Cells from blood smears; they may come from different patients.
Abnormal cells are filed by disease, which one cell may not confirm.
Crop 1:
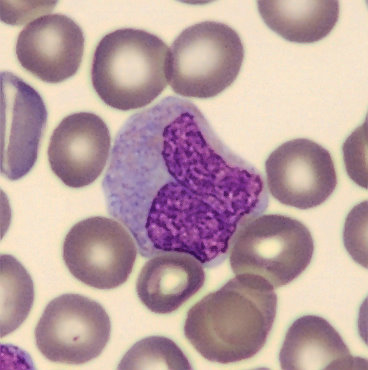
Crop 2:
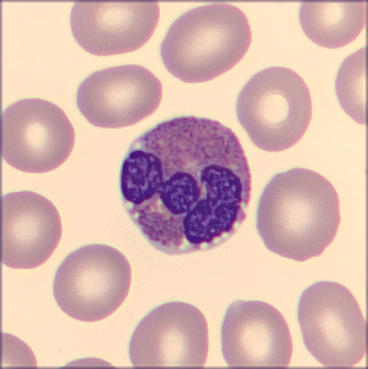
Crop 1: monocyte
Crop 2: eosinophil